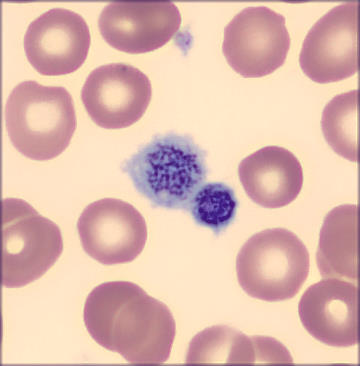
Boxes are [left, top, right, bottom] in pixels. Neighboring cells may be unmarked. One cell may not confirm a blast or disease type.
Peripheral blood smear.
[123, 133, 210, 212]: giant platelet